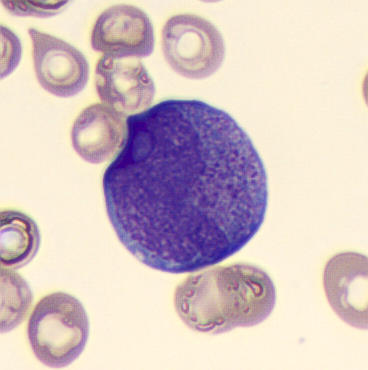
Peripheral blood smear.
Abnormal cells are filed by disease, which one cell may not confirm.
Classified as an acute promyelocytic leukemia (AML-M3) cell.